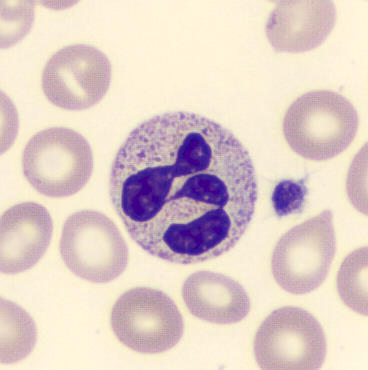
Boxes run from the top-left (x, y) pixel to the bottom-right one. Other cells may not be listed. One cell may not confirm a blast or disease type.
Blood smear, cell morphology.
(107, 108) to (259, 267): neutrophil